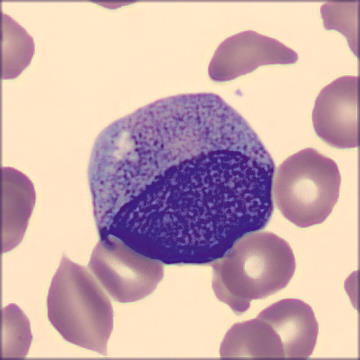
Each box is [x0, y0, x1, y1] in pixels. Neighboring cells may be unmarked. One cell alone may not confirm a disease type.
Microscope photo of a blood film.
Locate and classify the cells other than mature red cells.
Acute promyelocytic leukemia (AML-M3) cell: [86, 90, 277, 268]